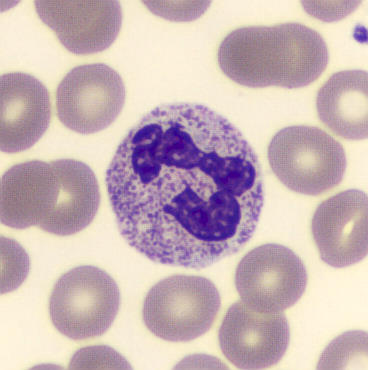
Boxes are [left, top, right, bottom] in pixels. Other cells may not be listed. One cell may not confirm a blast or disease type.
Stained blood film.
Neutrophil: [103, 100, 267, 271]